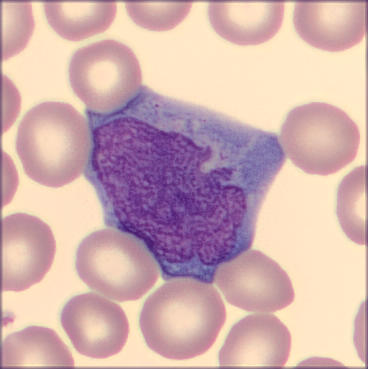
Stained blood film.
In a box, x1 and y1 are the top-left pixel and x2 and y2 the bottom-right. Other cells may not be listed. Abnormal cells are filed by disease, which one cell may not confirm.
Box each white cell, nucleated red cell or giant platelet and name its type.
Hyperbasophilic/activated lymphocyte: x1=83 y1=87 x2=280 y2=287